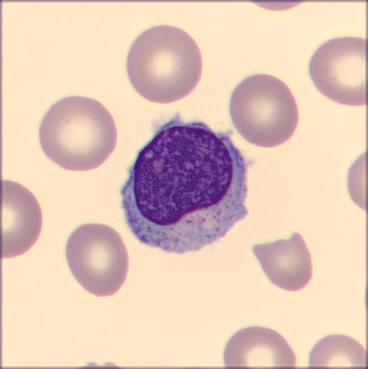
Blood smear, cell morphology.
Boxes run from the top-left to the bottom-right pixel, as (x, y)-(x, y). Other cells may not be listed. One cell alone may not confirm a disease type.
Large granular lymphocyte: (118, 116)-(250, 256)